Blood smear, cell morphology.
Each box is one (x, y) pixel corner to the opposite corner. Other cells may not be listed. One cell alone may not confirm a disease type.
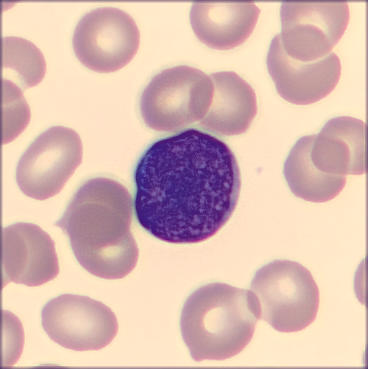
(130, 126) to (242, 245): lymphoblast